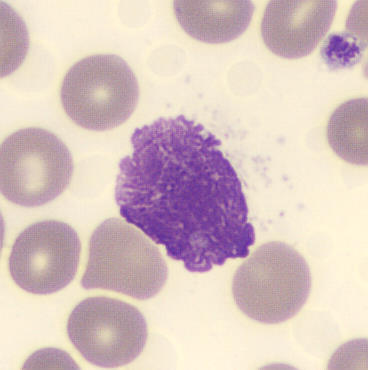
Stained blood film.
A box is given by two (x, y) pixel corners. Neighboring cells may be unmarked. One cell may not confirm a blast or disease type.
(111, 116)-(253, 274): lysed cell